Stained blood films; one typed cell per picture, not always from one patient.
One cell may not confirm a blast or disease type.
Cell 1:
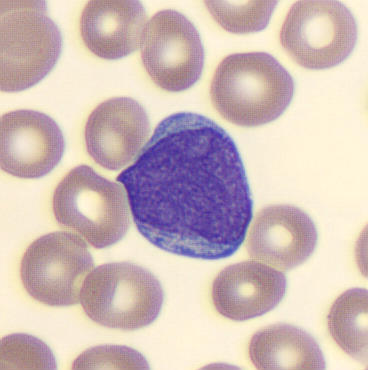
Myeloblast.
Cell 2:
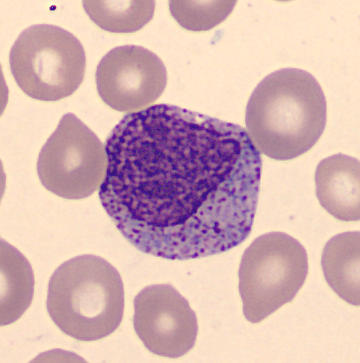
Myelocyte.
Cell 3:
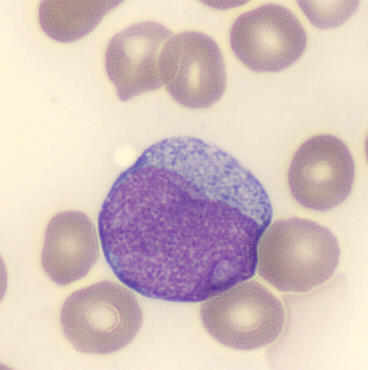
Undifferentiated blast.
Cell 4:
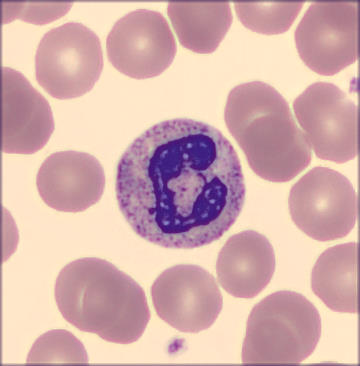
Neutrophil.